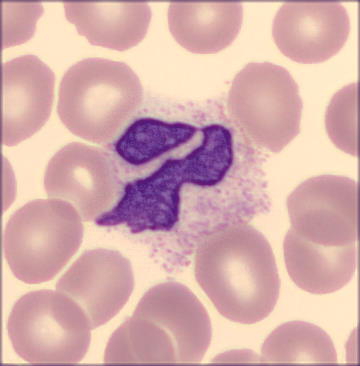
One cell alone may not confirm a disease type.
Microscope photo of a blood film.
Neutrophil.